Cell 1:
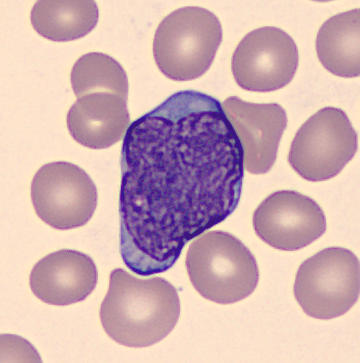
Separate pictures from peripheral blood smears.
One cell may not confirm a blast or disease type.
Lymphoblast.
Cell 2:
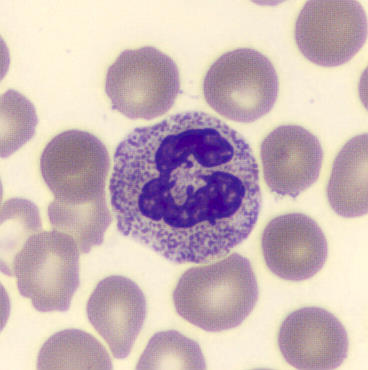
Neutrophil.